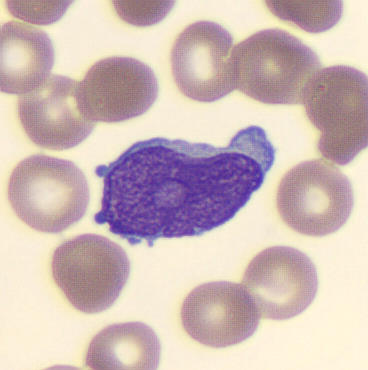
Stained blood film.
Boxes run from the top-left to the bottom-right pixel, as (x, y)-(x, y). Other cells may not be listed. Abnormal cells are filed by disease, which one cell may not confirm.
Undifferentiated blast: (89, 131)-(276, 245)